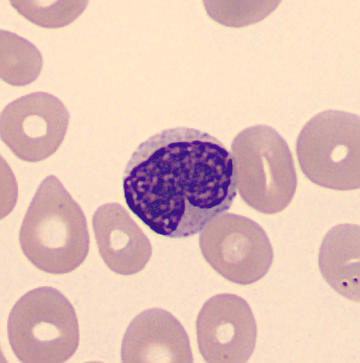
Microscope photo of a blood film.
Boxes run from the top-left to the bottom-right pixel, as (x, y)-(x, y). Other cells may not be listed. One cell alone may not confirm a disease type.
Metamyelocyte: (123, 123)-(237, 240)